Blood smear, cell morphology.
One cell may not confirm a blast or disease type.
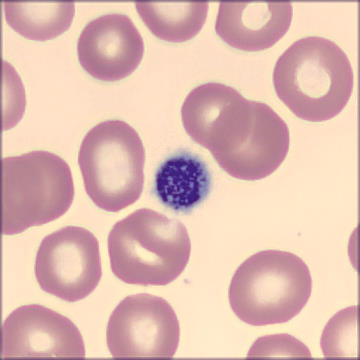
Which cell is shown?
Giant platelet.